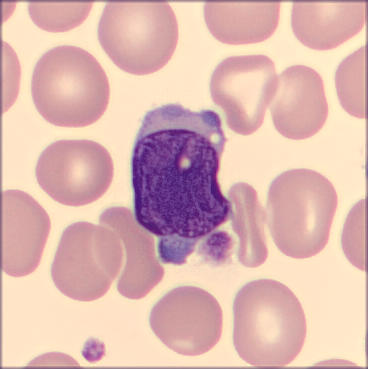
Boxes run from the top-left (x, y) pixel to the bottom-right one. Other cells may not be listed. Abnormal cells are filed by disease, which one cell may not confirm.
Blood smear, cell morphology.
Sézary cell: (128, 103) to (228, 263)